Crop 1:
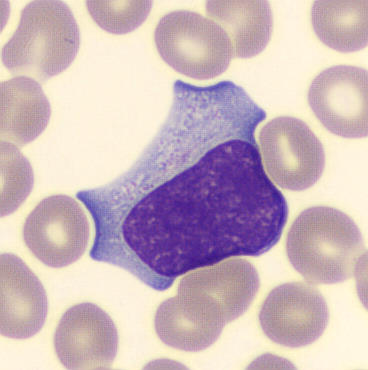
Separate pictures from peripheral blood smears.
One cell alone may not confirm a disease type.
Hyperbasophilic/activated lymphocyte.
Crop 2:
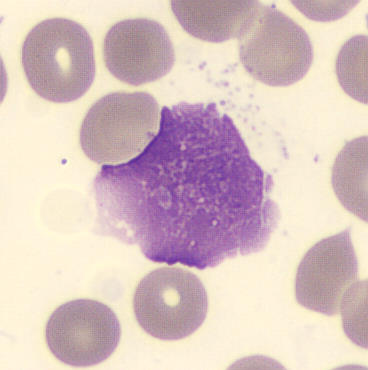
Lysed cell.